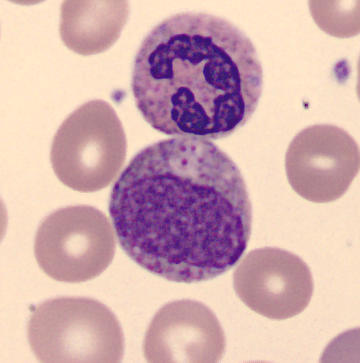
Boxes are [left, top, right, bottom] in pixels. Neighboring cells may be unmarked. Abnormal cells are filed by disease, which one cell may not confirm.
Stained blood film.
[99, 6, 272, 129]: neutrophil
[106, 135, 253, 284]: myelocyte